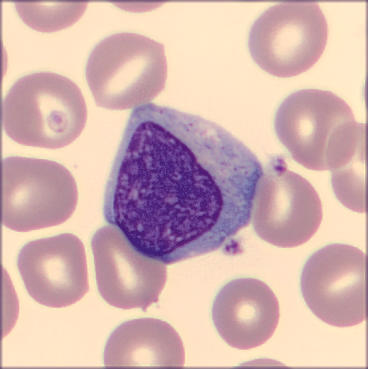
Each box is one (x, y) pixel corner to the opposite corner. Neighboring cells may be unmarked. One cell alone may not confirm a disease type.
Blood smear, cell morphology.
Hyperbasophilic/activated lymphocyte: (100, 102) to (261, 264)